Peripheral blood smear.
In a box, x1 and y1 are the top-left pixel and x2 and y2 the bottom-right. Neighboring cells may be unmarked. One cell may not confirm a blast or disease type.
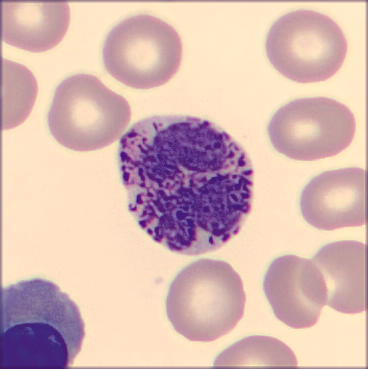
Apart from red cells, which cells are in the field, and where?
Erythroblast: x1=0 y1=268 x2=89 y2=369
Basophil: x1=116 y1=112 x2=256 y2=259